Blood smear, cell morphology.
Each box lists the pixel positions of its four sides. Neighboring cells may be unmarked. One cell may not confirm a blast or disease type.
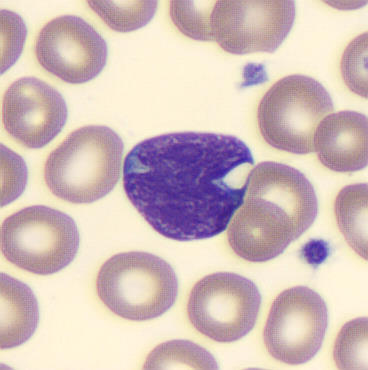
Lymphoblast: left=121, top=125, right=255, bottom=243